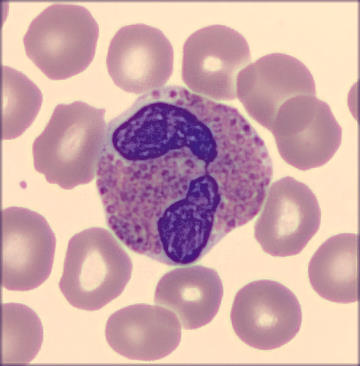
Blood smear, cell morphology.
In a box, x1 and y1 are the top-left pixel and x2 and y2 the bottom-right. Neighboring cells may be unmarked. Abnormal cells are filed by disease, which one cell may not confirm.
x1=95 y1=84 x2=270 y2=267: eosinophil